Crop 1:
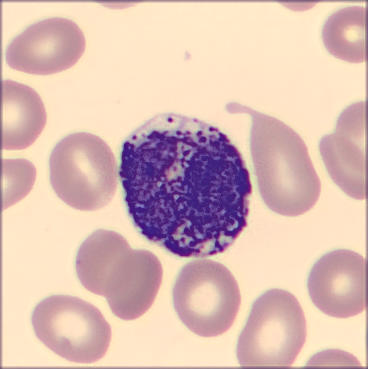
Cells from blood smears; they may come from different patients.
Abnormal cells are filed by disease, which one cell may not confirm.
Basophil.
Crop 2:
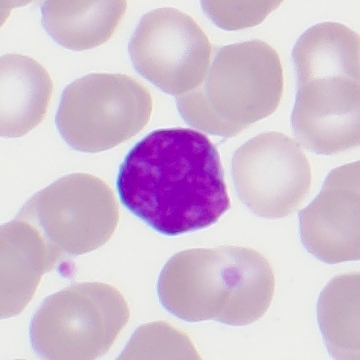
Follicular lymphoma cell.